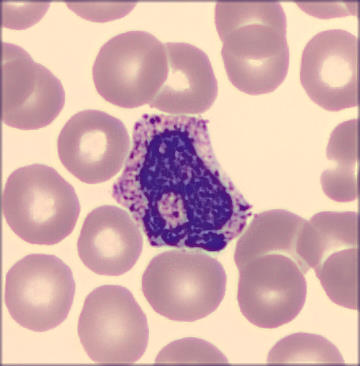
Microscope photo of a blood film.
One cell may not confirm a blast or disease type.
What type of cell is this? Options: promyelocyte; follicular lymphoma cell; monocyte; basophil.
This is a basophil.